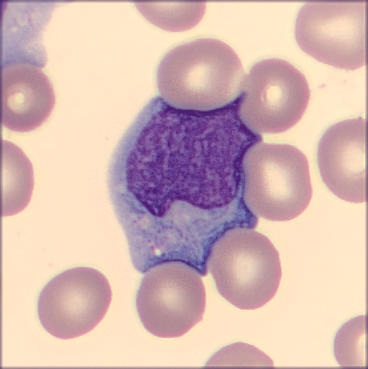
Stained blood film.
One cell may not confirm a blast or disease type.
Classified as a hyperbasophilic/activated lymphocyte.